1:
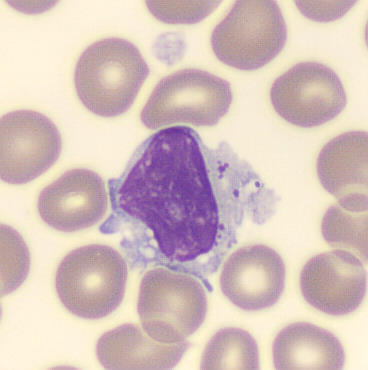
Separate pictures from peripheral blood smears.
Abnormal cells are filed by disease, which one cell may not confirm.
Large granular lymphocyte.
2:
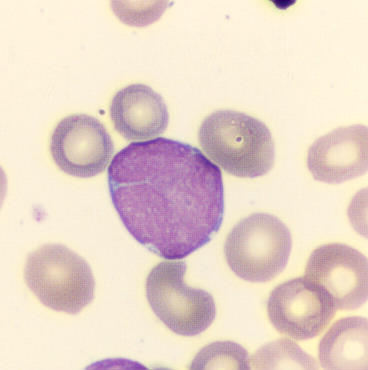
Lymphoblast.